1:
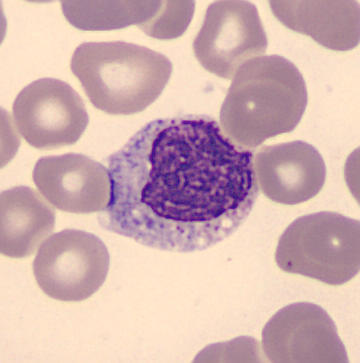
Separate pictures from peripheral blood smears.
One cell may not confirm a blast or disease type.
Myelocyte.
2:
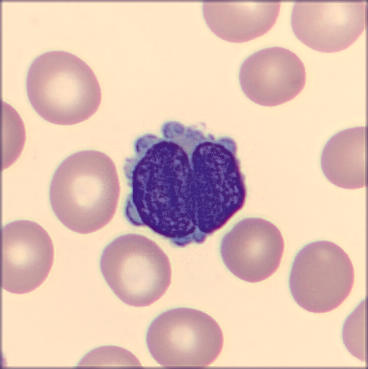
Sézary cell.
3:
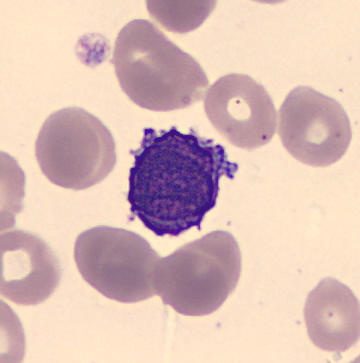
Acute promyelocytic leukemia (AML-M3) cell.
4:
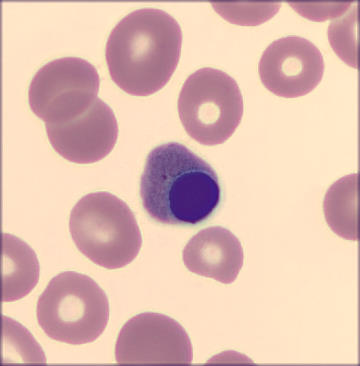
Erythroblast.
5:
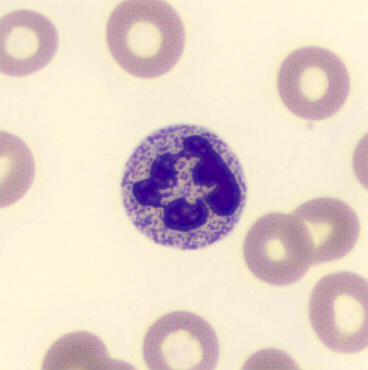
Neutrophil.
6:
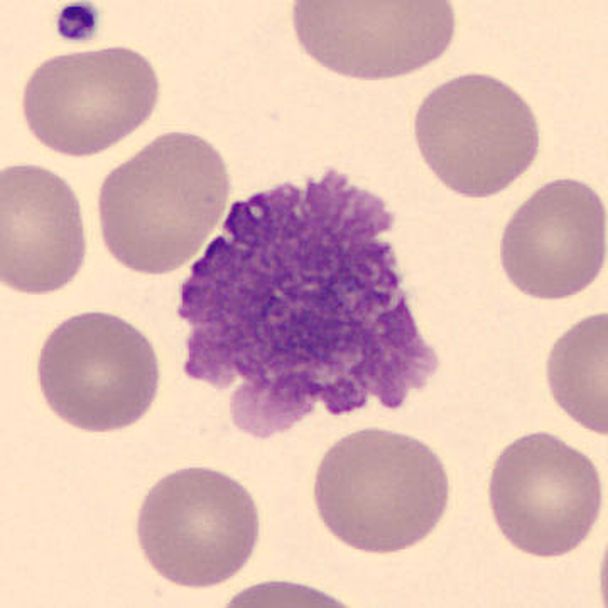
Lysed cell.
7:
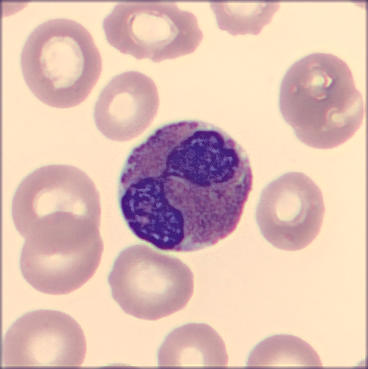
Eosinophil.
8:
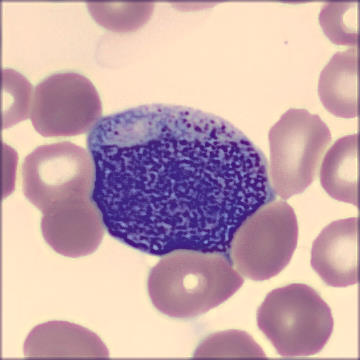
Promyelocyte.